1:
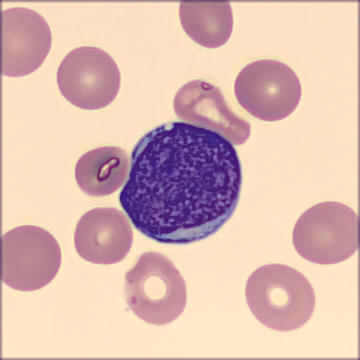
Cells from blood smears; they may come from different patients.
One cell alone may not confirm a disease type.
Lymphoblast.
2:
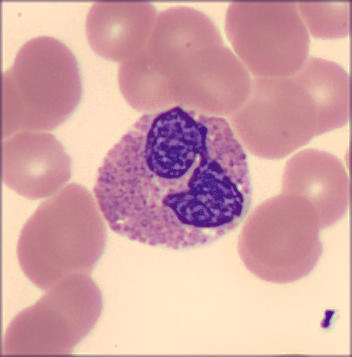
Eosinophil.
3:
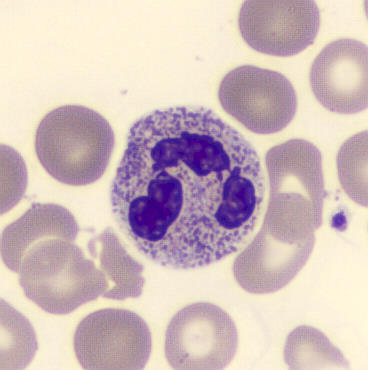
Neutrophil.